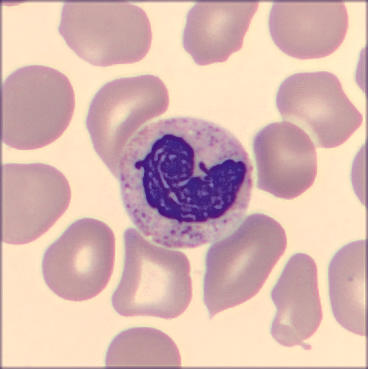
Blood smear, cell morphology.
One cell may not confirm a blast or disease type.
Neutrophil.